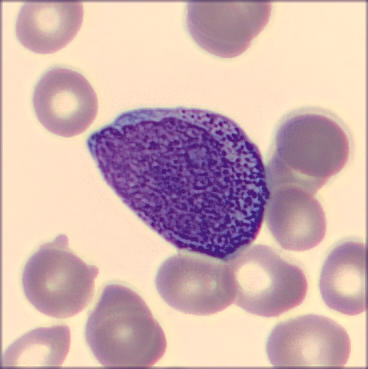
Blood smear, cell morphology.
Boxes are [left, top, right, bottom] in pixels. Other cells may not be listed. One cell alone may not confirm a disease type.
Acute promyelocytic leukemia (AML-M3) cell: [86, 102, 270, 261]